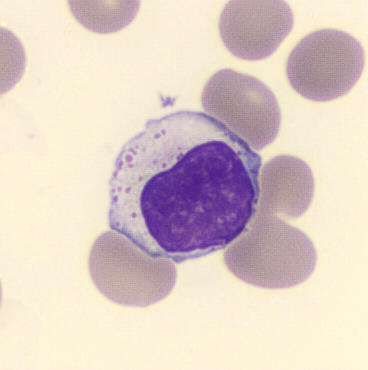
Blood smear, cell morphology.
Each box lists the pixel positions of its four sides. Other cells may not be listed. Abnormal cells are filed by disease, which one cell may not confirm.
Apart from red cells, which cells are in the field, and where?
Large granular lymphocyte: left=104, top=109, right=259, bottom=264